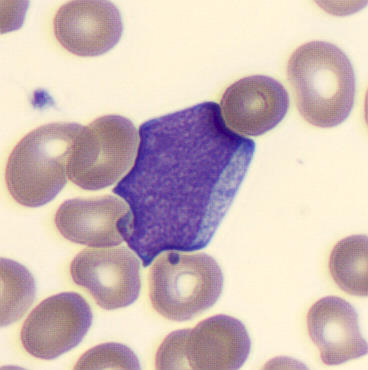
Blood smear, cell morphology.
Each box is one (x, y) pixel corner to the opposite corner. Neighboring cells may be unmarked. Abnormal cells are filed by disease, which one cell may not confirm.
Undifferentiated blast: (114, 98) to (259, 267)